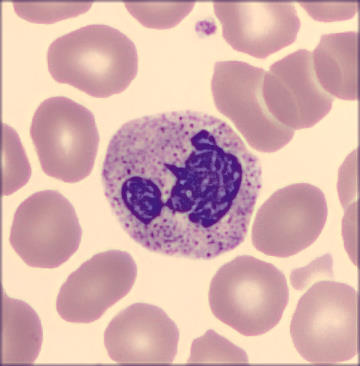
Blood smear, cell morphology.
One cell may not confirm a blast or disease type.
Cell type: neutrophil.